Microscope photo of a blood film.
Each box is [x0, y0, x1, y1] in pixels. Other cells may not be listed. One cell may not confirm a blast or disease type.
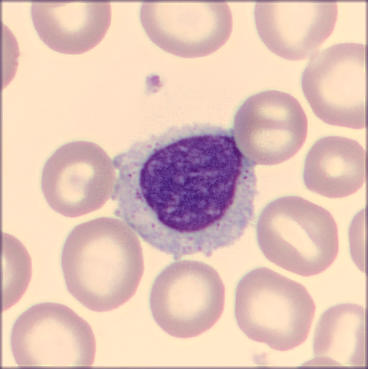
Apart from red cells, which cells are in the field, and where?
Large granular lymphocyte: [113, 122, 257, 260]